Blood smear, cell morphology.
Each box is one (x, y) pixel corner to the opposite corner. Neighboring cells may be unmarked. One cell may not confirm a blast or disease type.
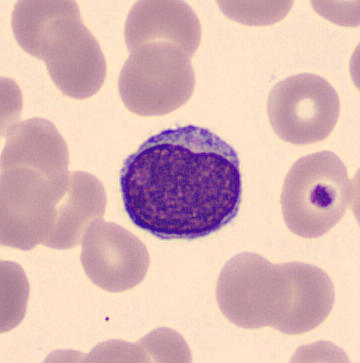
Marginal zone lymphoma cell: (118, 123) to (244, 242)